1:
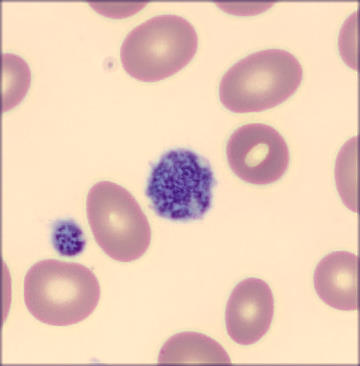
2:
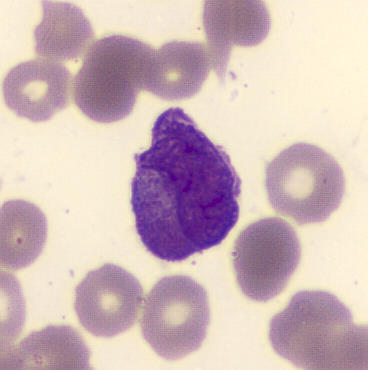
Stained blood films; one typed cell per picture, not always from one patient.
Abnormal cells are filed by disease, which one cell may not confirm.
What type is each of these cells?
1: giant platelet
2: acute promyelocytic leukemia (AML-M3) cell